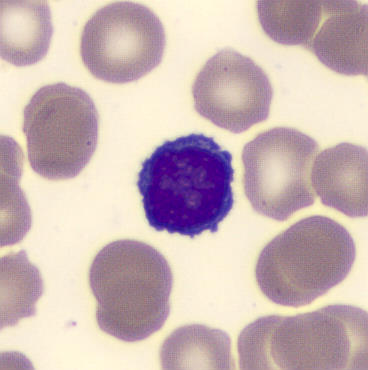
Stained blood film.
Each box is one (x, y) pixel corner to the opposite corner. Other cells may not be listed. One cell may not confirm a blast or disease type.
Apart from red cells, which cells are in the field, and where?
Lymphocyte: (135, 129) to (237, 239)